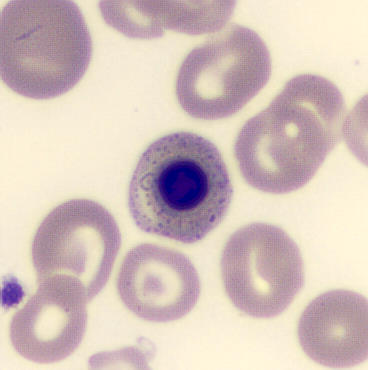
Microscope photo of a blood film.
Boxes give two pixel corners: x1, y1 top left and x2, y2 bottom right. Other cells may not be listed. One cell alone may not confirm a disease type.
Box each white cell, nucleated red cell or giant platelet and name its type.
Erythroblast: x1=127 y1=128 x2=233 y2=244